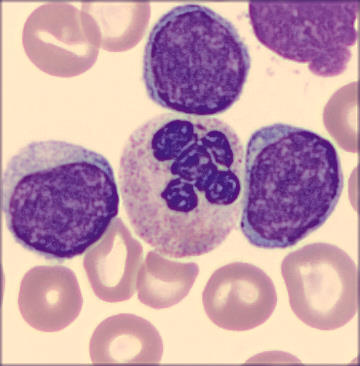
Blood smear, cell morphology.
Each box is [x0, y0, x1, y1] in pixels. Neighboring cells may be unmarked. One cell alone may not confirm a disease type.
Chronic lymphocytic leukemia cell: [2, 136, 118, 260]
Chronic lymphocytic leukemia cell: [141, 3, 252, 118]
Chronic lymphocytic leukemia cell: [238, 121, 343, 250]
3 cells are marked: chronic lymphocytic leukemia cell (3).